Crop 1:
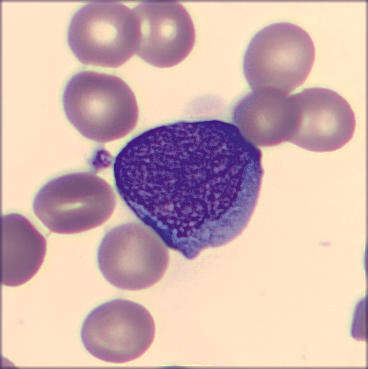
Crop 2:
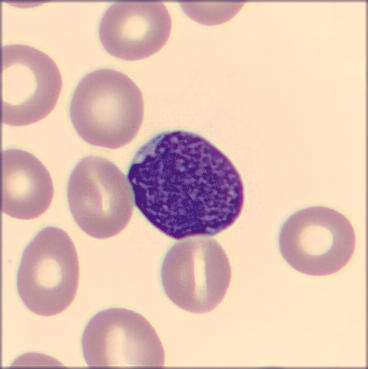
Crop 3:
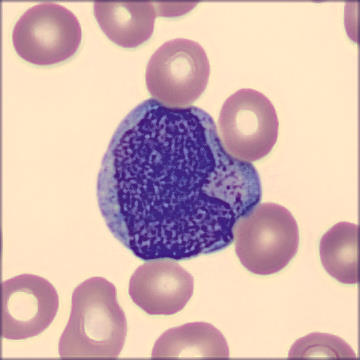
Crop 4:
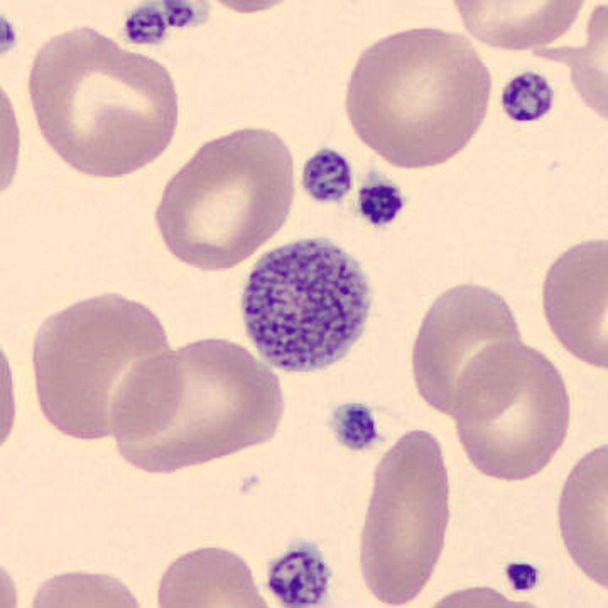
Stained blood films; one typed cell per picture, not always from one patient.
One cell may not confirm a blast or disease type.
Crop 1: lymphoblast
Crop 2: lymphoblast
Crop 3: acute promyelocytic leukemia (AML-M3) cell
Crop 4: giant platelet